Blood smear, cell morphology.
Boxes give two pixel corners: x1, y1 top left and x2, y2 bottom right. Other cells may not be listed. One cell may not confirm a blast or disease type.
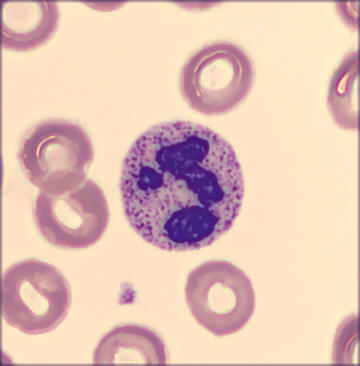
x1=118 y1=118 x2=246 y2=255: neutrophil